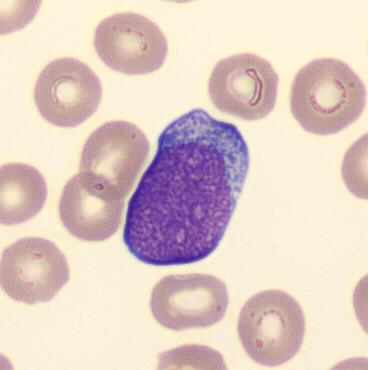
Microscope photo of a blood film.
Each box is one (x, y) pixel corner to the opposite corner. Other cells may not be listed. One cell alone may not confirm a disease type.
Myeloblast: (122, 106) to (255, 270)